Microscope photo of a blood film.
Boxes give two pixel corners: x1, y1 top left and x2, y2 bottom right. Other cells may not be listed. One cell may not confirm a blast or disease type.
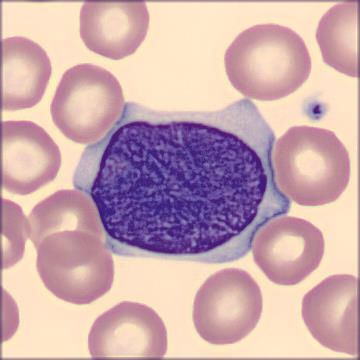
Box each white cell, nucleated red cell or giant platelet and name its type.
Sézary cell: x1=76 y1=100 x2=281 y2=264